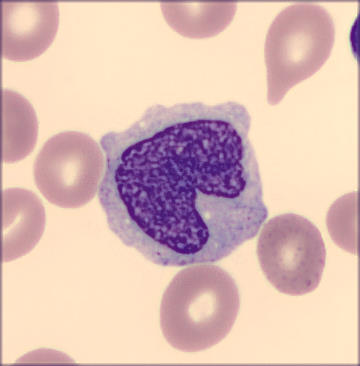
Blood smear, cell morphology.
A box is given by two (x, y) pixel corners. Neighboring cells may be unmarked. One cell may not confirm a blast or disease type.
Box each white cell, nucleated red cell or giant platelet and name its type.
Monocyte: (96, 99)-(267, 268)